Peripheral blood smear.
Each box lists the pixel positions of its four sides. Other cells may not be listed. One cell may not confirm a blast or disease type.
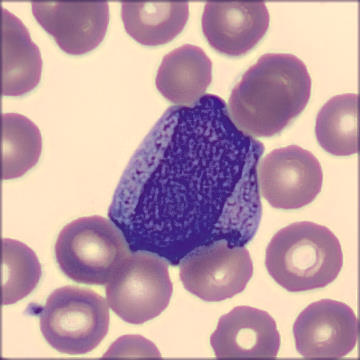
Acute promyelocytic leukemia (AML-M3) cell: left=106, top=94, right=268, bottom=270